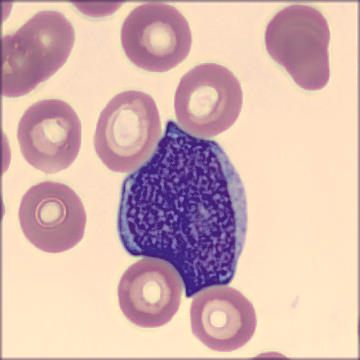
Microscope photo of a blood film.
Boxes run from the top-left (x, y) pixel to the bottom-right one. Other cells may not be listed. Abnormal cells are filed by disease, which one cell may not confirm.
(113, 120) to (251, 297): undifferentiated blast